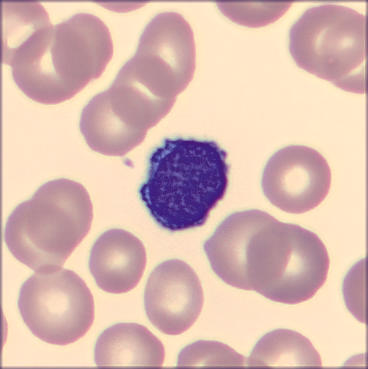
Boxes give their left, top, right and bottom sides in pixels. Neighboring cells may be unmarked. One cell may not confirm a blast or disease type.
Stained blood film.
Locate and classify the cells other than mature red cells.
Lymphocyte: left=137, top=133, right=230, bottom=231